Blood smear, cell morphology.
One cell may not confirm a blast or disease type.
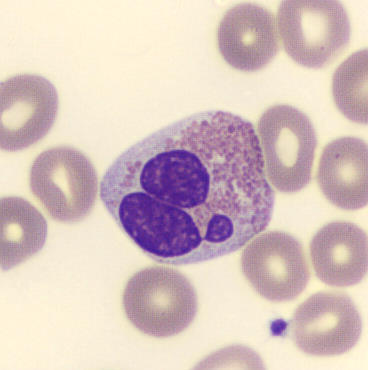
This is an eosinophil.